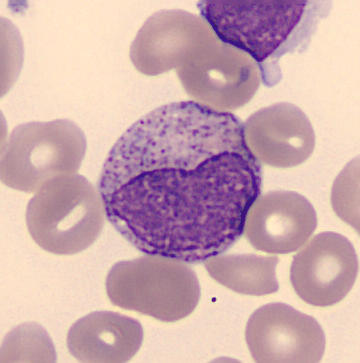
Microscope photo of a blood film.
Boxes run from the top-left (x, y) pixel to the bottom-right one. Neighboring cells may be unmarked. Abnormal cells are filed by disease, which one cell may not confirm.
Myelocyte: (96, 100) to (262, 265)